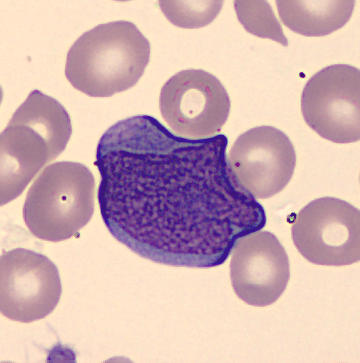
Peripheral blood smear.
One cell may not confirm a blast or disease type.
Cell type: myeloblast.